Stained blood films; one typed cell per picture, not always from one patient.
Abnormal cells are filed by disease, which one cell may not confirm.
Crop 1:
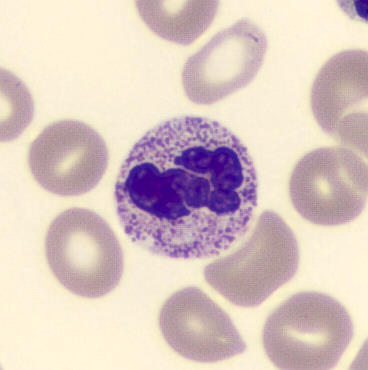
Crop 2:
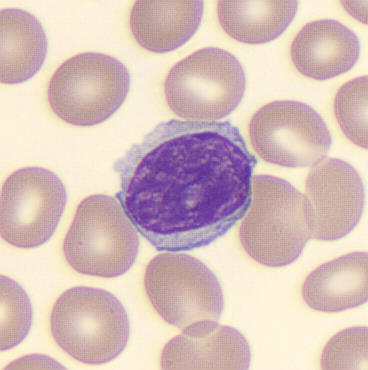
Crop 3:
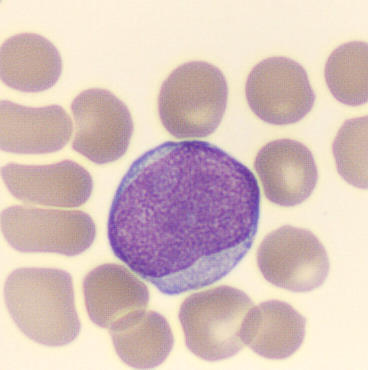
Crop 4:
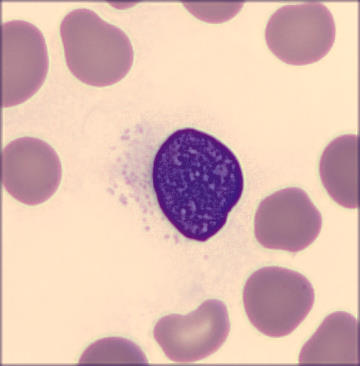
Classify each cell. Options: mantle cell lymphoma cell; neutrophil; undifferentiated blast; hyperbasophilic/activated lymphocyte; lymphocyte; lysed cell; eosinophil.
Crop 1: neutrophil
Crop 2: mantle cell lymphoma cell
Crop 3: undifferentiated blast
Crop 4: lysed cell